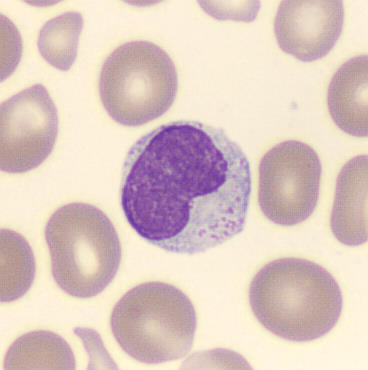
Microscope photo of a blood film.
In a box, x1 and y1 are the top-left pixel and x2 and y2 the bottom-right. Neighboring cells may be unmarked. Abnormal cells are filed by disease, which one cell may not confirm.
Large granular lymphocyte: x1=118 y1=118 x2=255 y2=259